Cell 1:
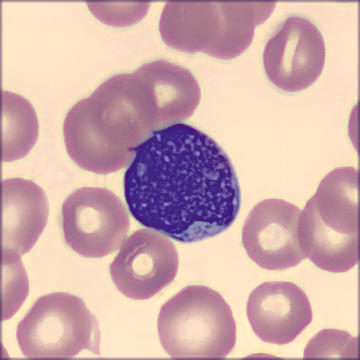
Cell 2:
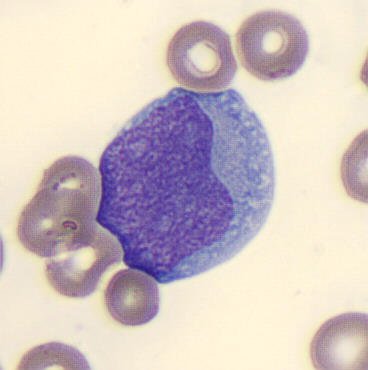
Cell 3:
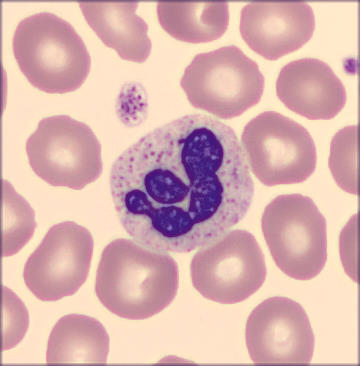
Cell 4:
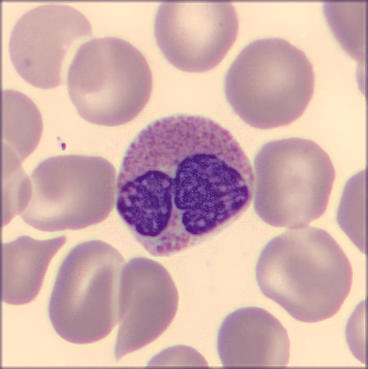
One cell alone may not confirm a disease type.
Stained blood films; one typed cell per picture, not always from one patient.
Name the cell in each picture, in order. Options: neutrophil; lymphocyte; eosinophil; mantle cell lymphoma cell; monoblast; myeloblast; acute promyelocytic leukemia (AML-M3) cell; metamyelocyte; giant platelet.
Cell 1: myeloblast
Cell 2: monoblast
Cell 3: neutrophil
Cell 4: eosinophil